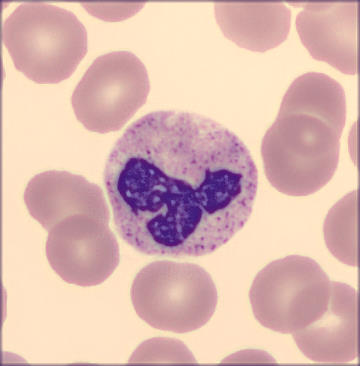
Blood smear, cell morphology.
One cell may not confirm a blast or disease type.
Cell type: neutrophil.